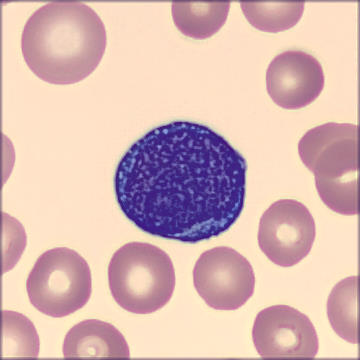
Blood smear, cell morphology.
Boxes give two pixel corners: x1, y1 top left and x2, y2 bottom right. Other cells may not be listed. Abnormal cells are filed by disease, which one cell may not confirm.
Lymphoblast: x1=113 y1=117 x2=250 y2=245